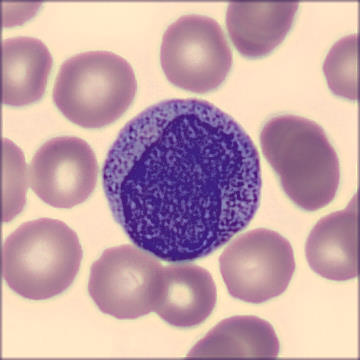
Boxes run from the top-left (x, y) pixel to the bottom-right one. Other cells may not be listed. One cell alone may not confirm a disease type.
Blood smear, cell morphology.
Acute promyelocytic leukemia (AML-M3) cell: (100, 97) to (263, 262)